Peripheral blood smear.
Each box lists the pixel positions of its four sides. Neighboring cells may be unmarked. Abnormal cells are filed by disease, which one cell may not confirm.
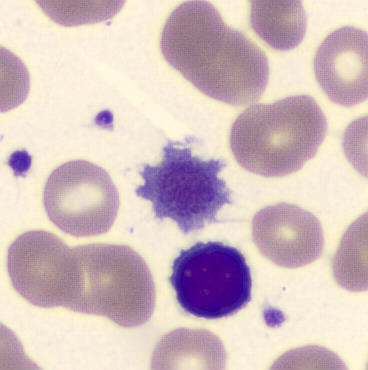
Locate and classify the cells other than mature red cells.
Giant platelet: left=136, top=142, right=234, bottom=232
Lymphocyte: left=163, top=246, right=255, bottom=313